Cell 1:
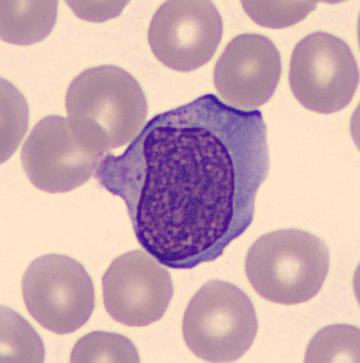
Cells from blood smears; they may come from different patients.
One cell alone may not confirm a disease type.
Hyperbasophilic/activated lymphocyte.
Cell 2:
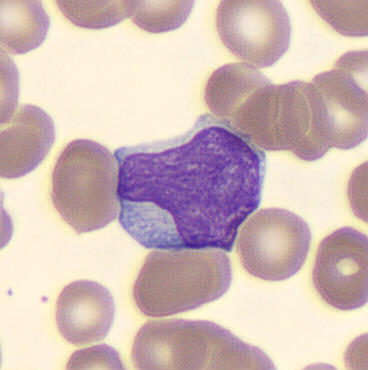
Lymphoblast.